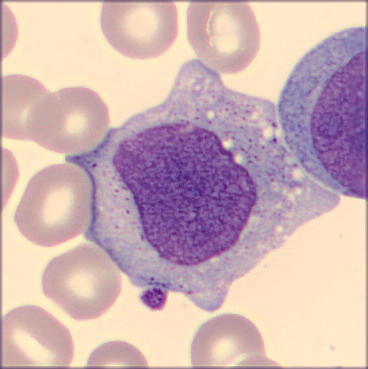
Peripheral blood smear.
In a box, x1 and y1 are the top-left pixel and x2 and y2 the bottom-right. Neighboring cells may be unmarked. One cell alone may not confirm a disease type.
x1=82 y1=59 x2=333 y2=311: monoblast
x1=280 y1=24 x2=368 y2=186: monoblast